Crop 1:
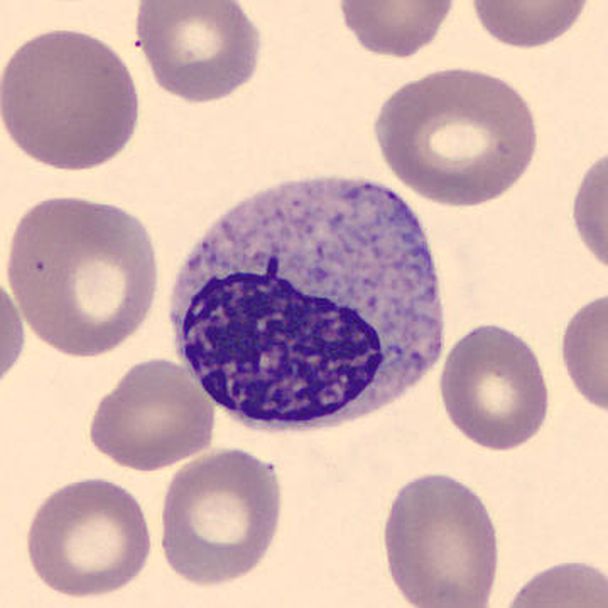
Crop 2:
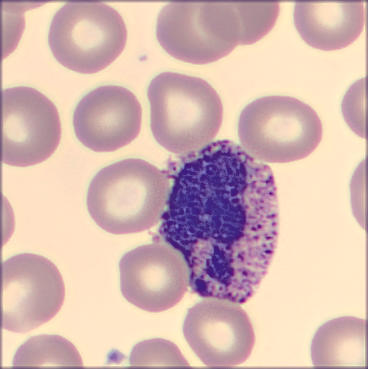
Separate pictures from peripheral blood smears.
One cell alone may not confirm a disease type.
Crop 1: myelocyte
Crop 2: basophil